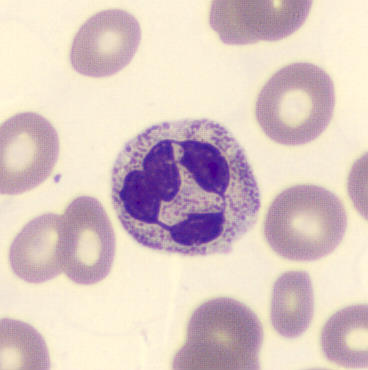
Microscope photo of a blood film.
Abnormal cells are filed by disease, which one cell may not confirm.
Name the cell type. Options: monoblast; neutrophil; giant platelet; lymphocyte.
Neutrophil.